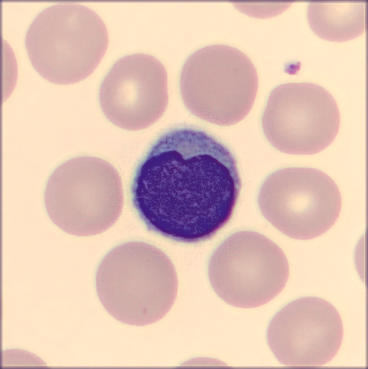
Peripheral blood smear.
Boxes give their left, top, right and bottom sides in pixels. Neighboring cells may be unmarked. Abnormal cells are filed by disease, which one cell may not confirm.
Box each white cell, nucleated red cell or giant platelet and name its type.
Chronic lymphocytic leukemia cell: left=130, top=124, right=241, bottom=242